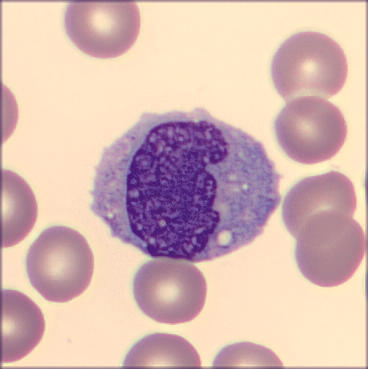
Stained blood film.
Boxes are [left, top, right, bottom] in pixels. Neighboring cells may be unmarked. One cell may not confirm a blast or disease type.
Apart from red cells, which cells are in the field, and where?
Monocyte: [87, 106, 282, 265]